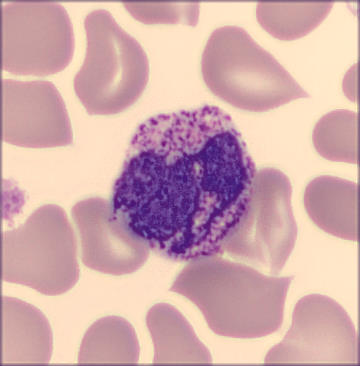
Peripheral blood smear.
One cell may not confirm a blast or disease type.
This is a basophil.